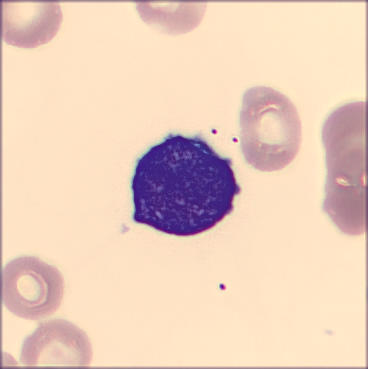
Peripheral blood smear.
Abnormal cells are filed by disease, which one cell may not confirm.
Cell type: lymphoblast.